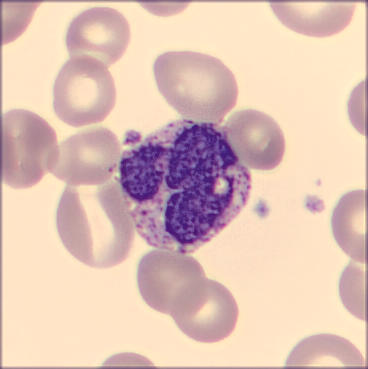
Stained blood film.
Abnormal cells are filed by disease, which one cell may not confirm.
Basophil.